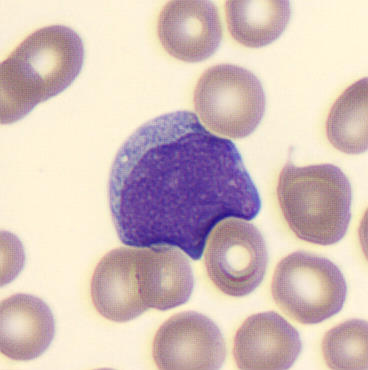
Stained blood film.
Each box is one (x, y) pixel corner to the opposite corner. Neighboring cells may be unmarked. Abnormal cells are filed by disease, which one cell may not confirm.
Myeloblast: (104, 105) to (260, 260)